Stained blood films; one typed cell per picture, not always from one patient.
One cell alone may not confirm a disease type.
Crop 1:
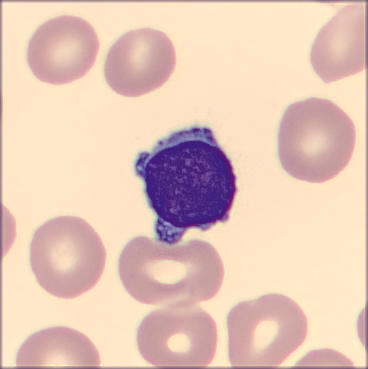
Lymphocyte.
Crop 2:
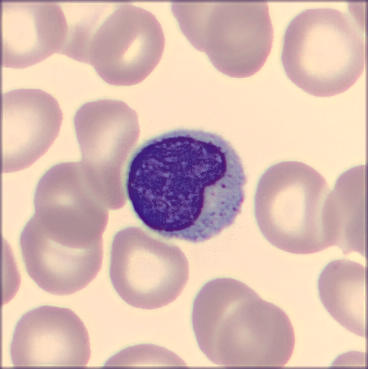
Large granular lymphocyte.
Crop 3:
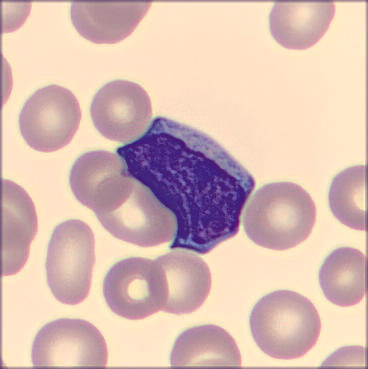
Chronic lymphocytic leukemia cell.
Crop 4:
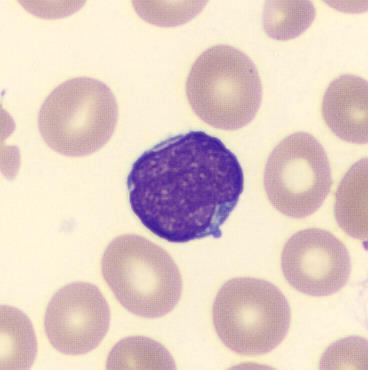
Mantle cell lymphoma cell.
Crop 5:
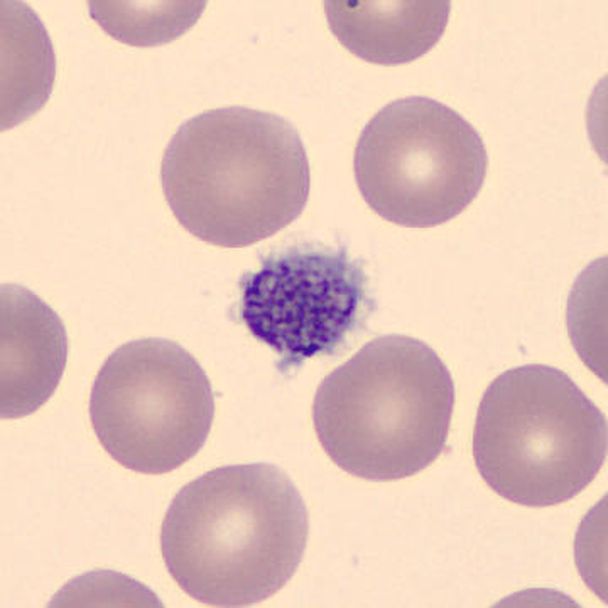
Giant platelet.
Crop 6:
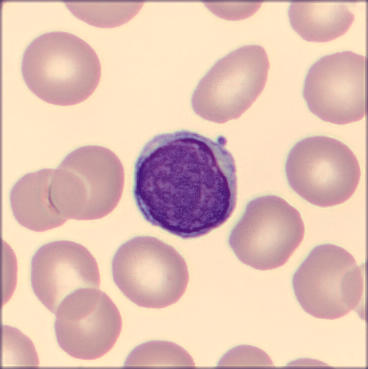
Lymphocyte.